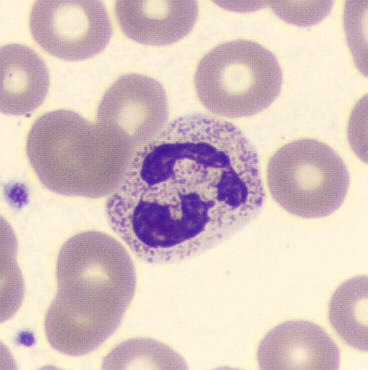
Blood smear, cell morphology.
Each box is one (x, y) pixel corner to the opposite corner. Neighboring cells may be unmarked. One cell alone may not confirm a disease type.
Neutrophil: (105, 112) to (266, 266)